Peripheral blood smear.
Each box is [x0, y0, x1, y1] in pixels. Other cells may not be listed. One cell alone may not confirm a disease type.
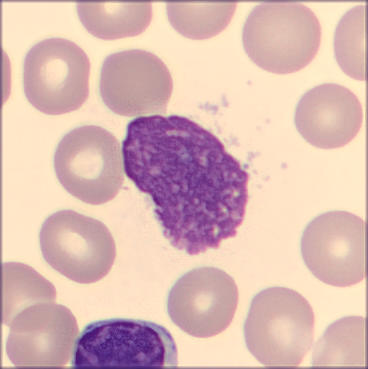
[122, 112, 250, 255]: lysed cell